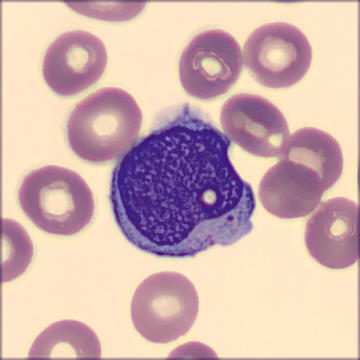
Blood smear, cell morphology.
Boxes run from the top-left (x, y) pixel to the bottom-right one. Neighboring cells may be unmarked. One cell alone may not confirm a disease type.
Acute promyelocytic leukemia (AML-M3) cell: (108, 104) to (255, 259)